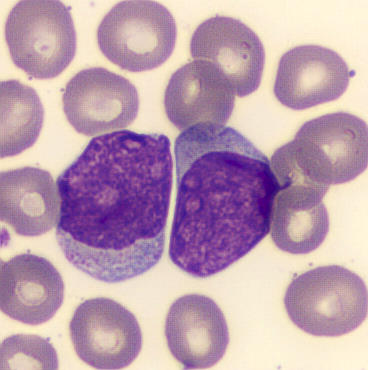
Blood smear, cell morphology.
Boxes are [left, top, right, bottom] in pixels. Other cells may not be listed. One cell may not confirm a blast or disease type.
Myeloblast: [50, 127, 178, 285]
Myeloblast: [164, 120, 277, 280]